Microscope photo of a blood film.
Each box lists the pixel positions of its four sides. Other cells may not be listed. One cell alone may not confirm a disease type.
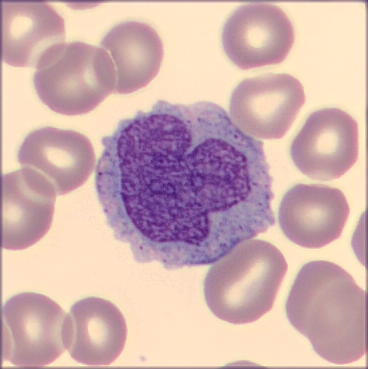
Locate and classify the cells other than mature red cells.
Monocyte: left=94, top=97, right=273, bottom=269